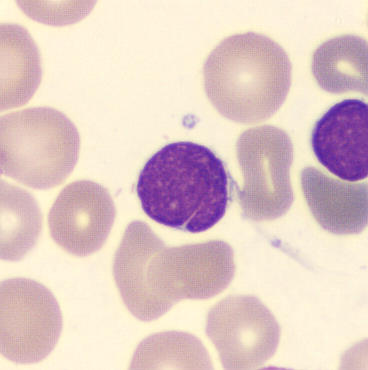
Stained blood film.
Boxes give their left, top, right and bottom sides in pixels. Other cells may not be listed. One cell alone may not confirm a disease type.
Follicular lymphoma cell: left=133, top=138, right=233, bottom=234